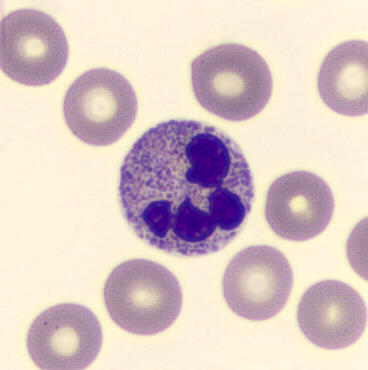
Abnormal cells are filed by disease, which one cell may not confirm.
Microscope photo of a blood film.
Neutrophil.